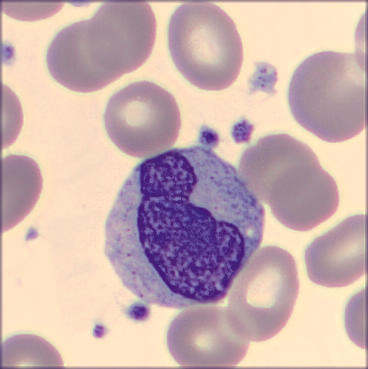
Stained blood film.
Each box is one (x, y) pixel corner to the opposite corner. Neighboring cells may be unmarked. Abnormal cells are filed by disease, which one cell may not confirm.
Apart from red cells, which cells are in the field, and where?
Monocyte: (102, 144) to (263, 307)